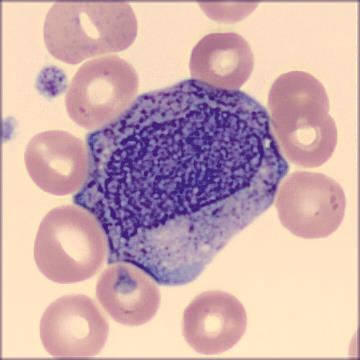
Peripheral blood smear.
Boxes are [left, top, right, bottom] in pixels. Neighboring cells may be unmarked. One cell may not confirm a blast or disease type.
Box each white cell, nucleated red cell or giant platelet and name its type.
Promyelocyte: [77, 77, 286, 287]